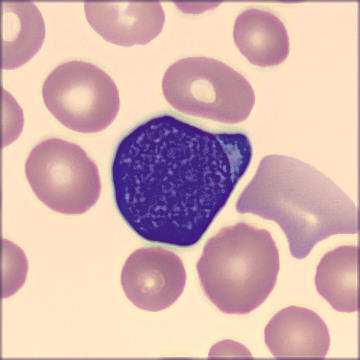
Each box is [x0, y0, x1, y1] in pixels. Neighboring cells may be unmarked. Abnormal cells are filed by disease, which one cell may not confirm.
Microscope photo of a blood film.
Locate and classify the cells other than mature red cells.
Lymphoblast: [109, 113, 252, 248]